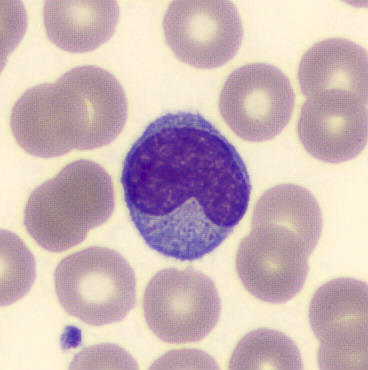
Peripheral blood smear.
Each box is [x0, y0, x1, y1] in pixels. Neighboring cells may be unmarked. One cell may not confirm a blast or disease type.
[119, 108, 255, 262]: hyperbasophilic/activated lymphocyte